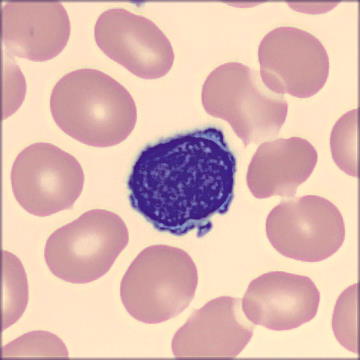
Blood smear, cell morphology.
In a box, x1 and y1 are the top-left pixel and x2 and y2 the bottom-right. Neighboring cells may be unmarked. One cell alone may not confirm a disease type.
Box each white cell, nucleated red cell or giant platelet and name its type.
Chronic lymphocytic leukemia cell: x1=126 y1=124 x2=238 y2=237